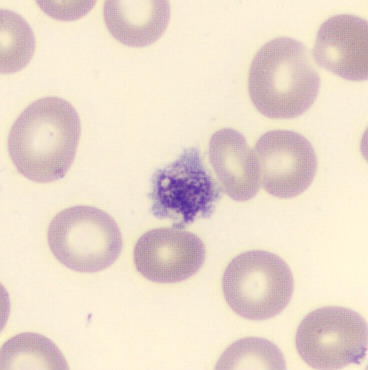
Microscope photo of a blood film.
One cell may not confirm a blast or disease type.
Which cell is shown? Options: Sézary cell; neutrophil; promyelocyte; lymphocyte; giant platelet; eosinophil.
This is a giant platelet.